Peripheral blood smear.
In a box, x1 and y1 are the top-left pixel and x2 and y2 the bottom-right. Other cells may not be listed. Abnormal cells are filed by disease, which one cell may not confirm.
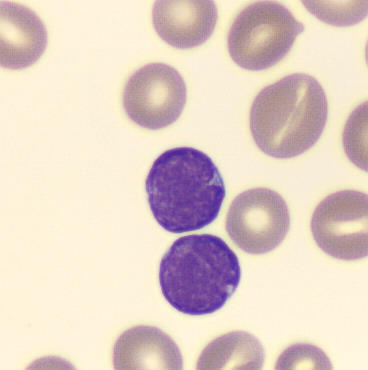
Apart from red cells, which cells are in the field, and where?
Follicular lymphoma cell: x1=142 y1=143 x2=228 y2=234
Follicular lymphoma cell: x1=156 y1=231 x2=241 y2=315